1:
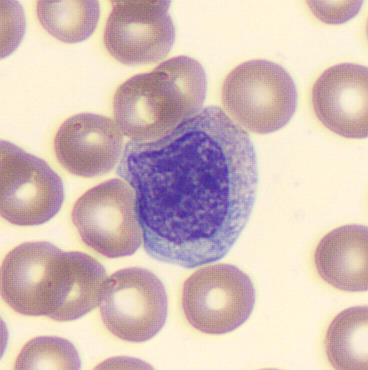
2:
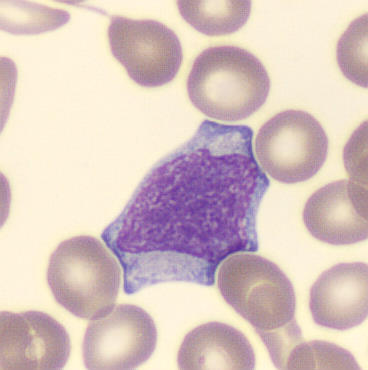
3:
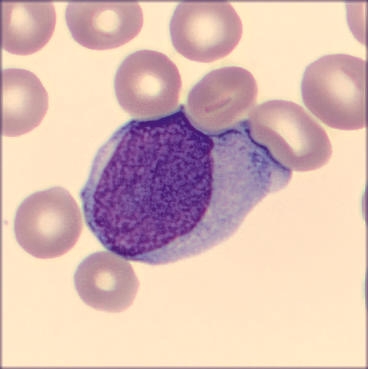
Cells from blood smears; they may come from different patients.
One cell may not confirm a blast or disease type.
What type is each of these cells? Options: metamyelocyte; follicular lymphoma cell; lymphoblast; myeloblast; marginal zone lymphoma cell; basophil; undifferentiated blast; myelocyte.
1: myelocyte
2: undifferentiated blast
3: myeloblast